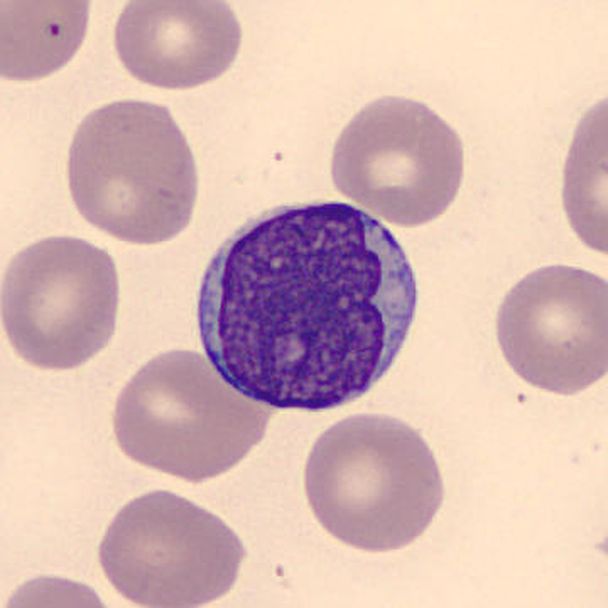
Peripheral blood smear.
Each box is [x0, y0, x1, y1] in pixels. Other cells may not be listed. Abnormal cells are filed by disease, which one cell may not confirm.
Marginal zone lymphoma cell: [196, 198, 423, 415]